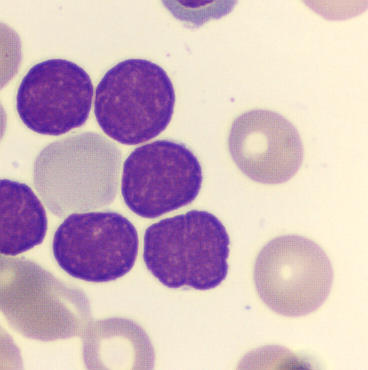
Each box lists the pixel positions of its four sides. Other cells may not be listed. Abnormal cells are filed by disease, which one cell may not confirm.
Microscope photo of a blood film.
Follicular lymphoma cell: left=50, top=209, right=141, bottom=283
Follicular lymphoma cell: left=92, top=55, right=179, bottom=145
Follicular lymphoma cell: left=120, top=136, right=204, bottom=218
Follicular lymphoma cell: left=140, top=208, right=233, bottom=292
4 cells are marked: follicular lymphoma cell (4).